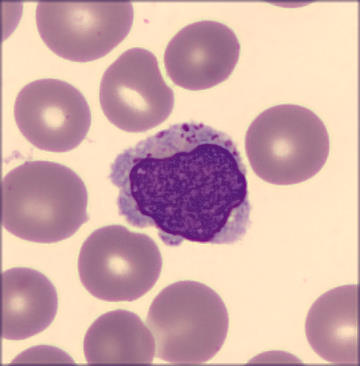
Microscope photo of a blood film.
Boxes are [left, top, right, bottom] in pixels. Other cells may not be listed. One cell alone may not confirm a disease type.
Large granular lymphocyte: [110, 121, 251, 246]